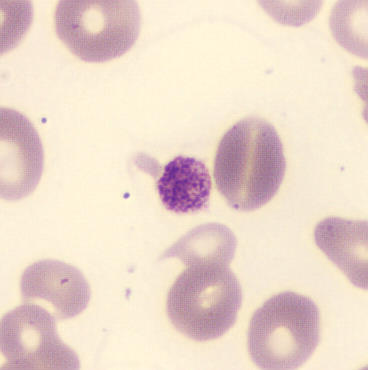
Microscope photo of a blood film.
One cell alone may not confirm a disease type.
The cell is a giant platelet.